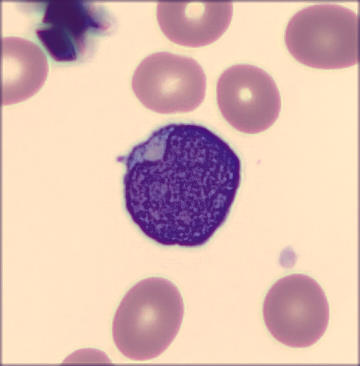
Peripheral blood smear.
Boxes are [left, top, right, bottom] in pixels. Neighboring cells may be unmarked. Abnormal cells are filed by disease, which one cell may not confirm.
[119, 120, 244, 248]: lymphoblast